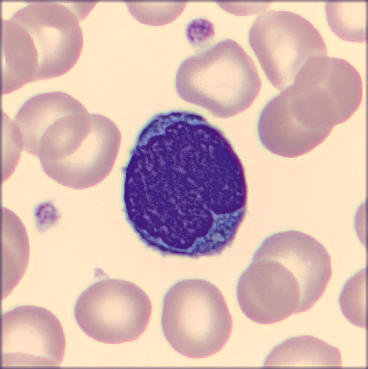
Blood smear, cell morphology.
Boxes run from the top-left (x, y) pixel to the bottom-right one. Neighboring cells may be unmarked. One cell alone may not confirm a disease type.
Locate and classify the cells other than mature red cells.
Sézary cell: (119, 106) to (250, 258)